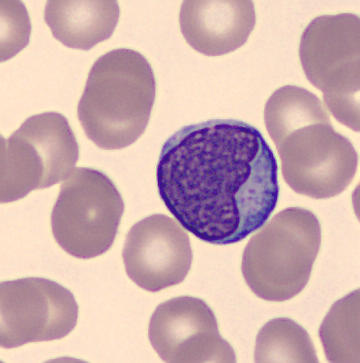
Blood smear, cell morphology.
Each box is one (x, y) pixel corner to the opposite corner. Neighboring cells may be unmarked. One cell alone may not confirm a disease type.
(153, 116) to (280, 245): hyperbasophilic/activated lymphocyte